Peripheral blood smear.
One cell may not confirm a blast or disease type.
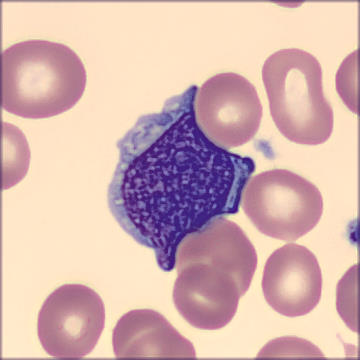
The cell is an undifferentiated blast.